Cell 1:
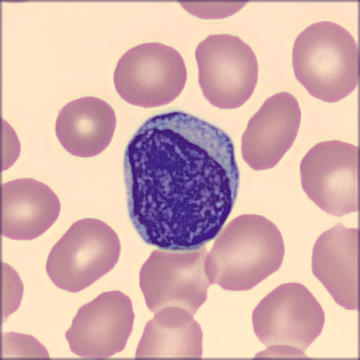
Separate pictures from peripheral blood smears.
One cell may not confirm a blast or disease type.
Chronic lymphocytic leukemia cell.
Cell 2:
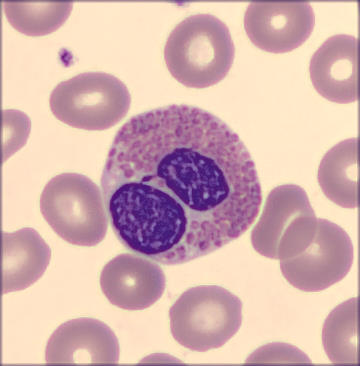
Eosinophil.
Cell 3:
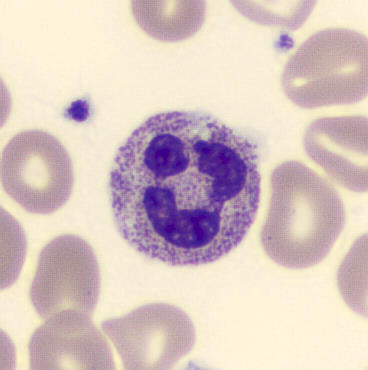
Neutrophil.